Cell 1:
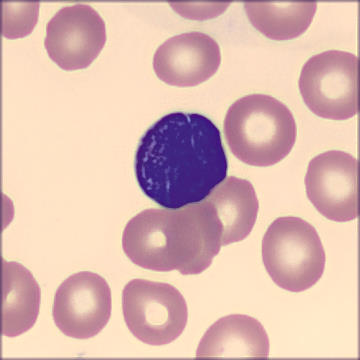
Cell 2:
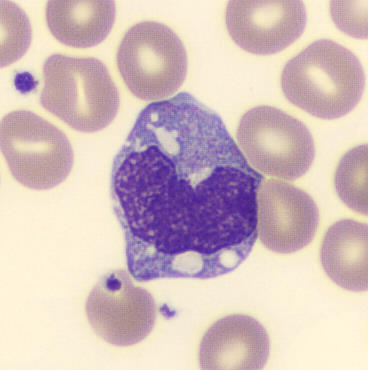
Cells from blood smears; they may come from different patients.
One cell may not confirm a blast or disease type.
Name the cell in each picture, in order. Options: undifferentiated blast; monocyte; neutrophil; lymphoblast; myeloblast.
Cell 1: undifferentiated blast
Cell 2: monocyte